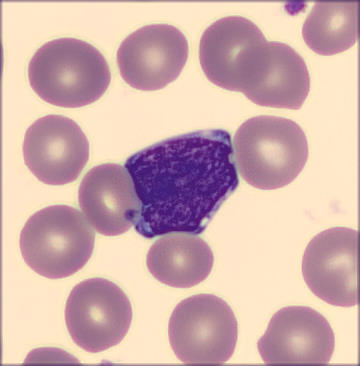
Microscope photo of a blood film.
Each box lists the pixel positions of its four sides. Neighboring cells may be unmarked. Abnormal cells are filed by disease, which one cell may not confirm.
Follicular lymphoma cell: left=124, top=125, right=237, bottom=239